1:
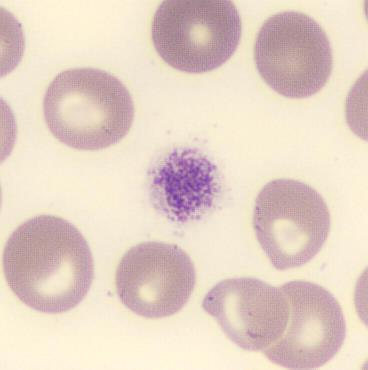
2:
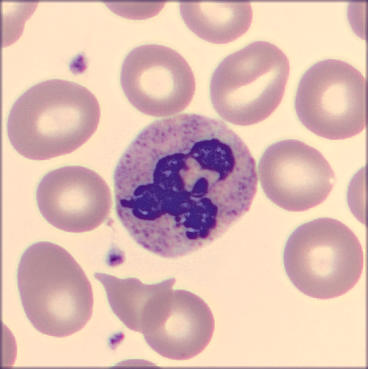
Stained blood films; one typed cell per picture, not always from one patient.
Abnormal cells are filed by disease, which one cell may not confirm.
1: giant platelet
2: neutrophil